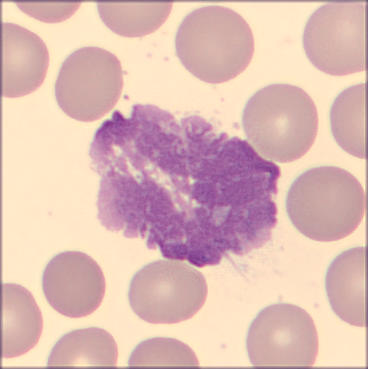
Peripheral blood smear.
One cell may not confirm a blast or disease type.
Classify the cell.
Lysed cell.